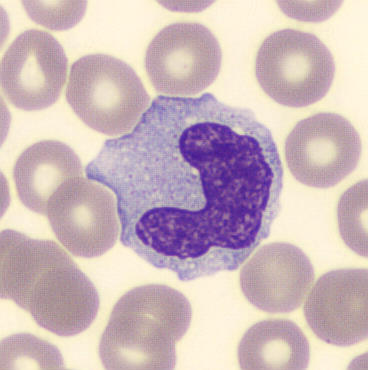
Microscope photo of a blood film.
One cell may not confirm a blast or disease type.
Monocyte.